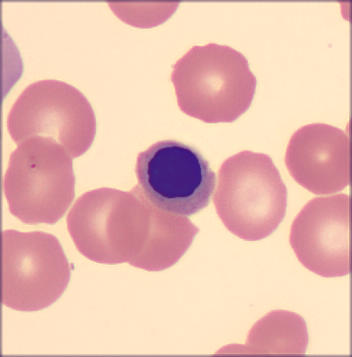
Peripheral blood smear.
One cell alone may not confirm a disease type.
Erythroblast.